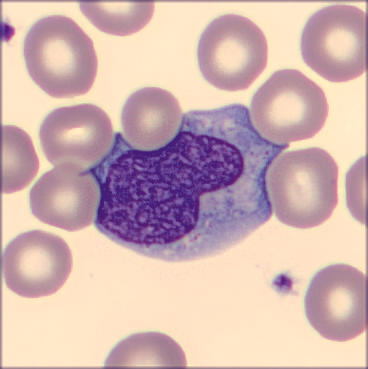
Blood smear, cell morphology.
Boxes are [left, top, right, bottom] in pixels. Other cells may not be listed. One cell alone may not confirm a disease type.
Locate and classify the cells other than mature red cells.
Hyperbasophilic/activated lymphocyte: [87, 104, 284, 264]